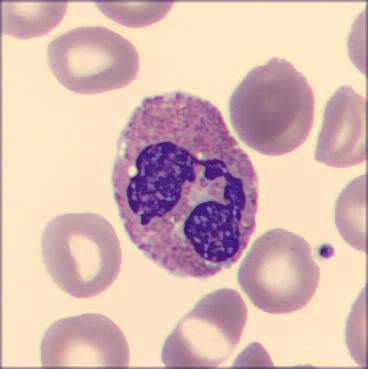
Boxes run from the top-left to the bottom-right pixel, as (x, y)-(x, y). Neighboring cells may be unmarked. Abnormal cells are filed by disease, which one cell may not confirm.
Microscope photo of a blood film.
Eosinophil: (109, 91)-(260, 280)